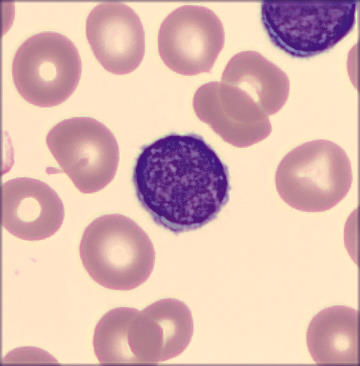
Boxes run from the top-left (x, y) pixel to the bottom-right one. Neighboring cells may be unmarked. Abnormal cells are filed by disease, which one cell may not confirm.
Peripheral blood smear.
Chronic lymphocytic leukemia cell: (130, 130) to (231, 234)